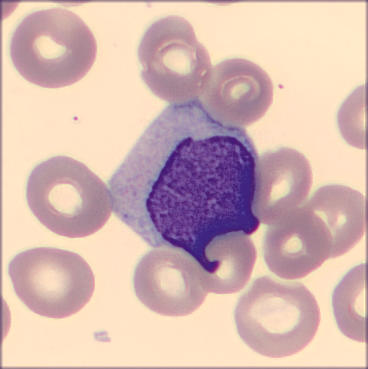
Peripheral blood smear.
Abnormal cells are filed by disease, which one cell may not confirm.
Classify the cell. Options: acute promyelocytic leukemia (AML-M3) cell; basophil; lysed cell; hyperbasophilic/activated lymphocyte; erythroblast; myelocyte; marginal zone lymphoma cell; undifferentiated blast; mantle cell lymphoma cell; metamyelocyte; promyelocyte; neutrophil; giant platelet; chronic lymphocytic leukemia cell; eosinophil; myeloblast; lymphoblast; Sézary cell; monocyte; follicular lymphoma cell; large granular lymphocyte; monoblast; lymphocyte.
Myeloblast.